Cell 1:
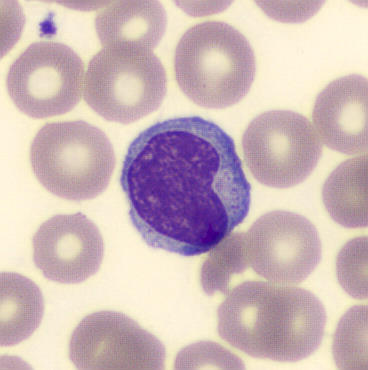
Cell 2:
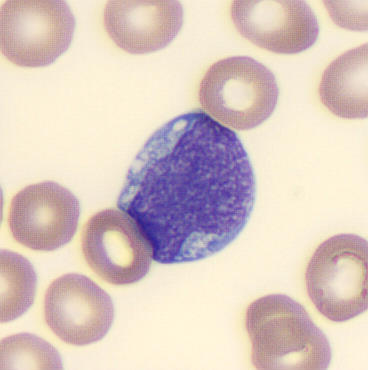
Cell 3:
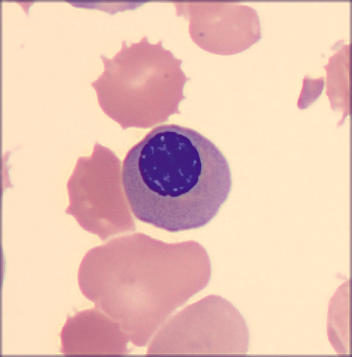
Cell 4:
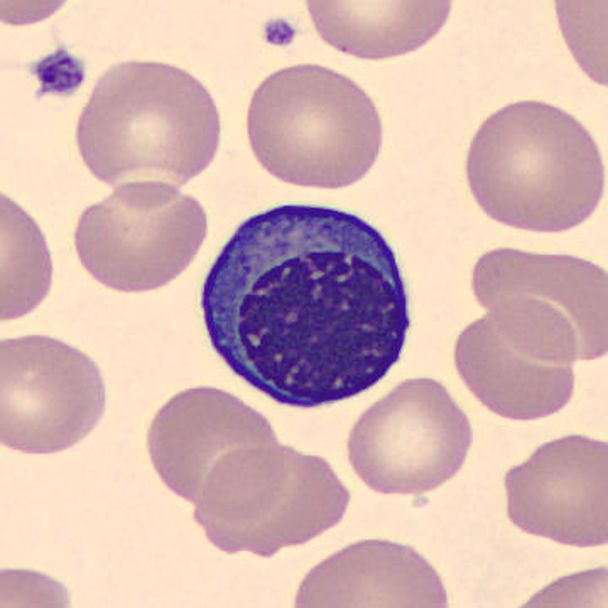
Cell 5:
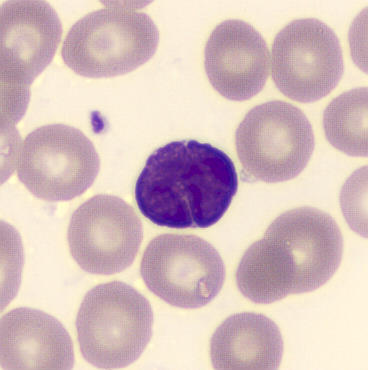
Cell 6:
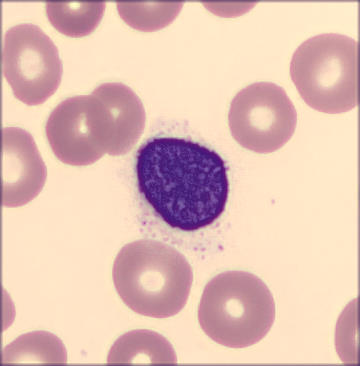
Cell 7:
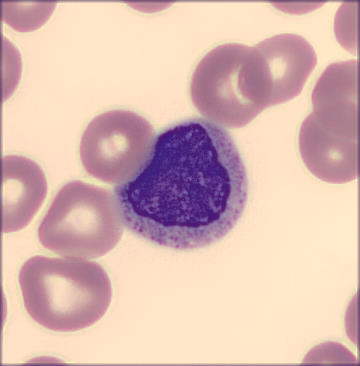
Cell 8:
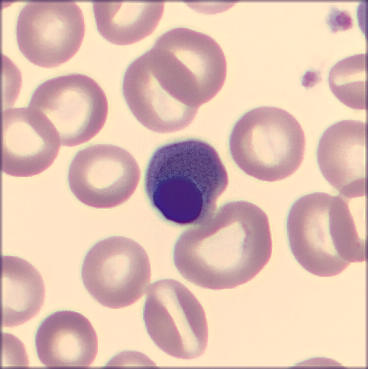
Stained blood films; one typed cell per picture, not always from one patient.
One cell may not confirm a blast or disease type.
Cell 1: hyperbasophilic/activated lymphocyte
Cell 2: undifferentiated blast
Cell 3: erythroblast
Cell 4: erythroblast
Cell 5: follicular lymphoma cell
Cell 6: lysed cell
Cell 7: myelocyte
Cell 8: erythroblast